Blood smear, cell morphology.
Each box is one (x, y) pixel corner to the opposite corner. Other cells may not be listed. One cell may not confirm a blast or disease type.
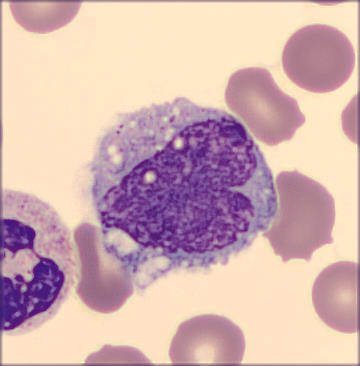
(84, 96) to (272, 287): monocyte